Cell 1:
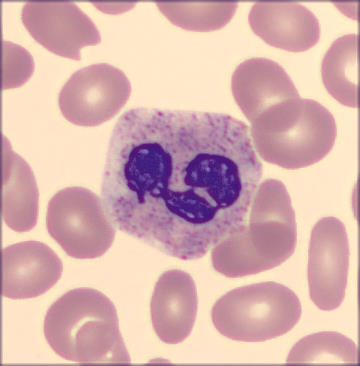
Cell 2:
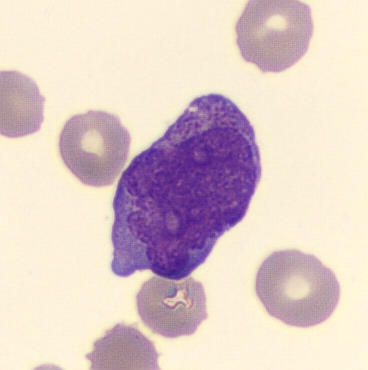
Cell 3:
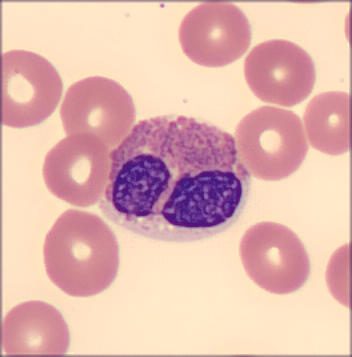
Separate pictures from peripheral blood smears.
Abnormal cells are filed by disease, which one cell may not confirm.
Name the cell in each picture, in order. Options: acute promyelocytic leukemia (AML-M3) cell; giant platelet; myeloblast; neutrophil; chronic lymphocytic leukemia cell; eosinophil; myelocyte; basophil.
Cell 1: neutrophil
Cell 2: acute promyelocytic leukemia (AML-M3) cell
Cell 3: eosinophil